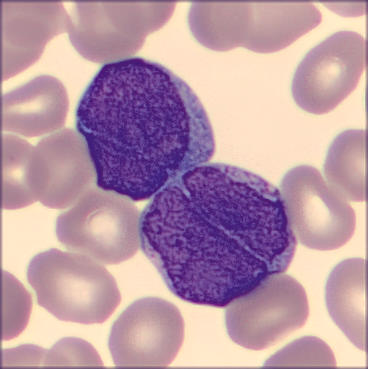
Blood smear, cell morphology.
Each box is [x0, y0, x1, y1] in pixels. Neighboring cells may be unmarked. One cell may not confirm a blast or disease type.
Myeloblast: [74, 56, 213, 201]
Myeloblast: [136, 161, 295, 307]